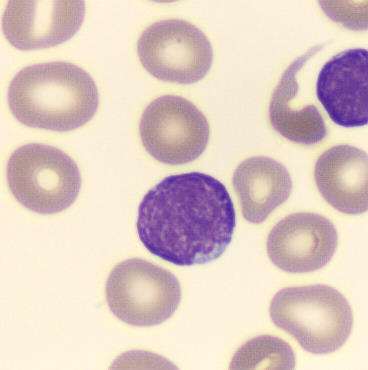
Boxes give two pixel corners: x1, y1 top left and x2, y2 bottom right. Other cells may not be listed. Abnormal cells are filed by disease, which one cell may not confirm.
Blood smear, cell morphology.
x1=134 y1=169 x2=239 y2=268: follicular lymphoma cell